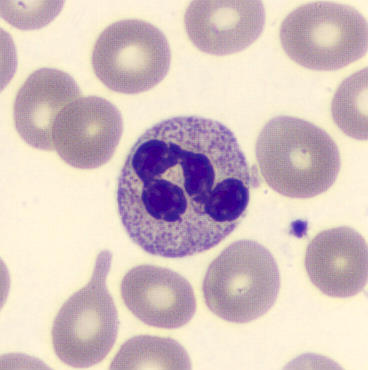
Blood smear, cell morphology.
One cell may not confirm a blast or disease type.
Cell type: neutrophil.